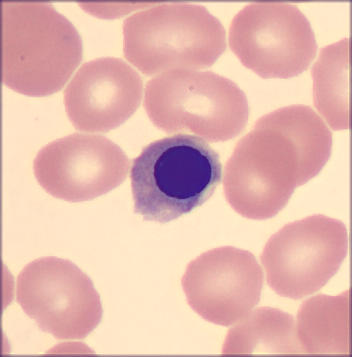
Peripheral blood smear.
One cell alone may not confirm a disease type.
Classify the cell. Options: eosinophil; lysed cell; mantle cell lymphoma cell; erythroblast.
This is an erythroblast.